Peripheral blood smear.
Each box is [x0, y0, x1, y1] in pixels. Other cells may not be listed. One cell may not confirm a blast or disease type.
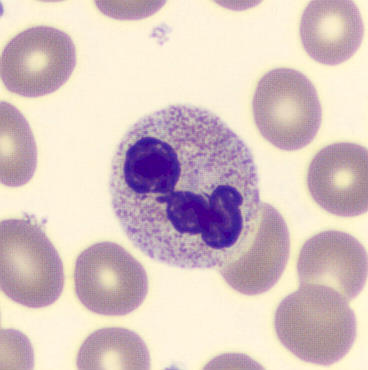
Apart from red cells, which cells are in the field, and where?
Neutrophil: [106, 102, 260, 271]